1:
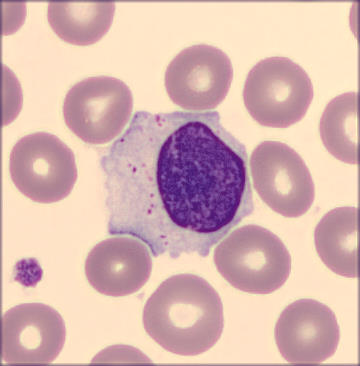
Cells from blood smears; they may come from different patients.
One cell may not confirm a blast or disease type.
Large granular lymphocyte.
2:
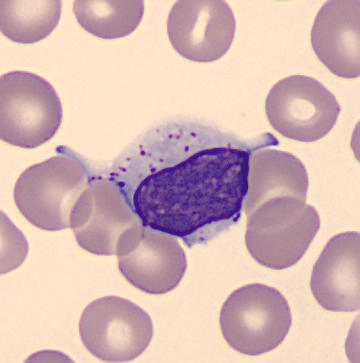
Large granular lymphocyte.
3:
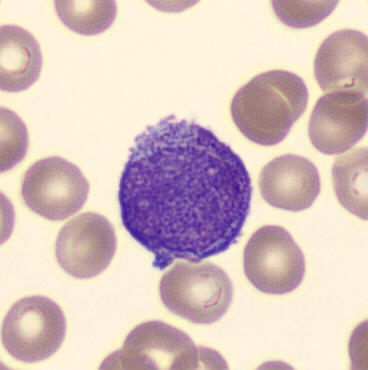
Acute promyelocytic leukemia (AML-M3) cell.